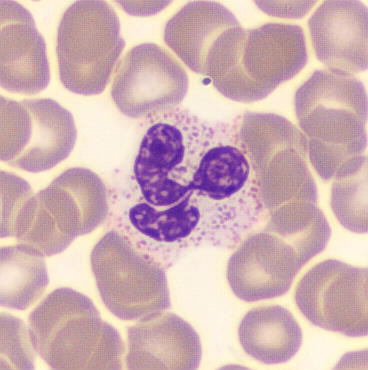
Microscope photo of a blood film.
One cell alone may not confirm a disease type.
Cell type: neutrophil.